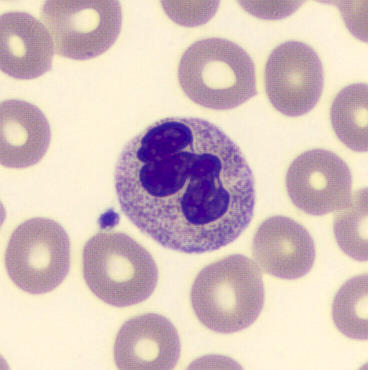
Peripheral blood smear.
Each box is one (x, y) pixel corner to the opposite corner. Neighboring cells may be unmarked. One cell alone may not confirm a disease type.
Neutrophil: (113, 114) to (259, 257)